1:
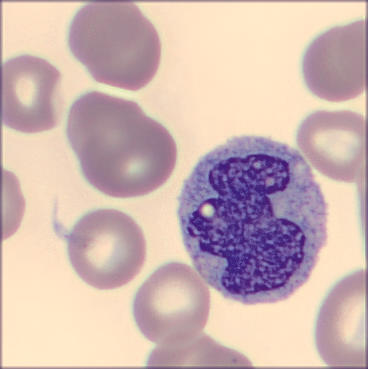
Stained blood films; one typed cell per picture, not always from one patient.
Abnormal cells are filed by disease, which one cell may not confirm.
Monocyte.
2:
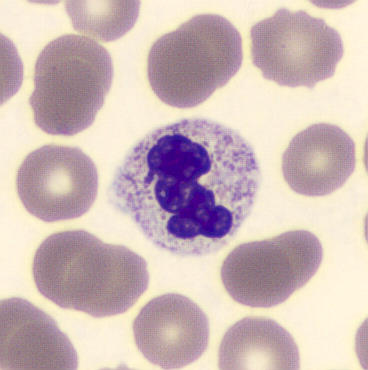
Neutrophil.
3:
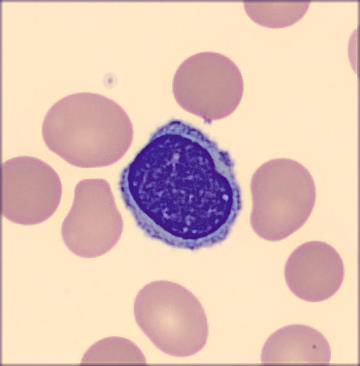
Lymphocyte.